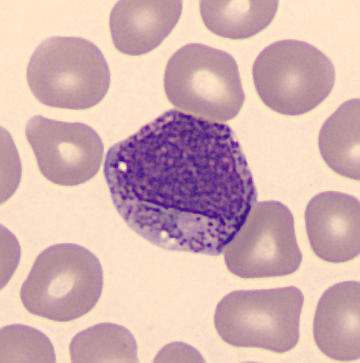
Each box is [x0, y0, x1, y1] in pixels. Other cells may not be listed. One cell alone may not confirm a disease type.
Microscope photo of a blood film.
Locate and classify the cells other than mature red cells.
Myelocyte: [102, 105, 256, 255]